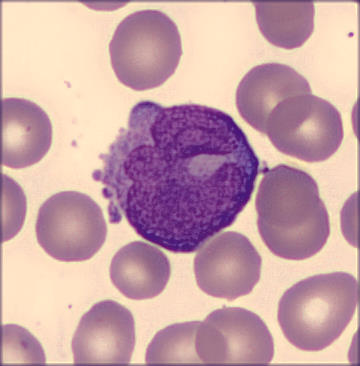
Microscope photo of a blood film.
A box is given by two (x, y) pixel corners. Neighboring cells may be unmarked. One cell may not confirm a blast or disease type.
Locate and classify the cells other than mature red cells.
Acute promyelocytic leukemia (AML-M3) cell: (99, 99)-(259, 254)